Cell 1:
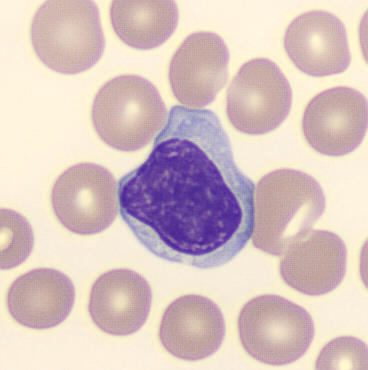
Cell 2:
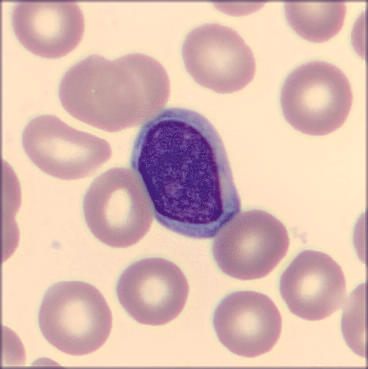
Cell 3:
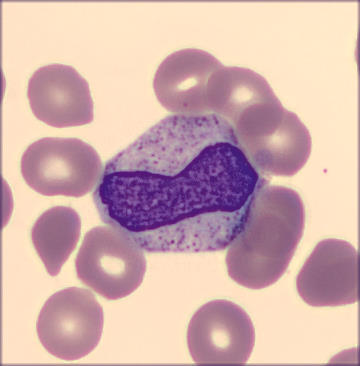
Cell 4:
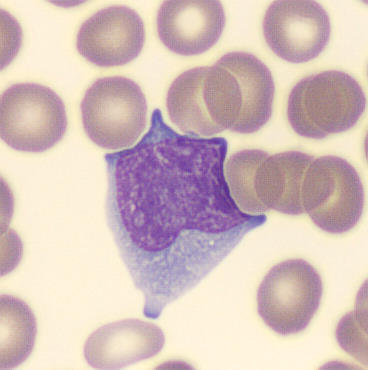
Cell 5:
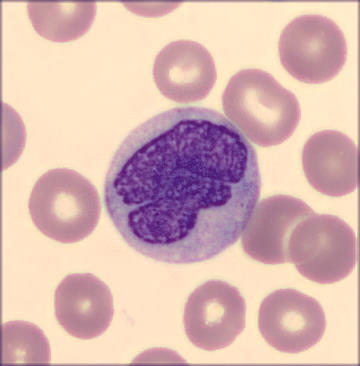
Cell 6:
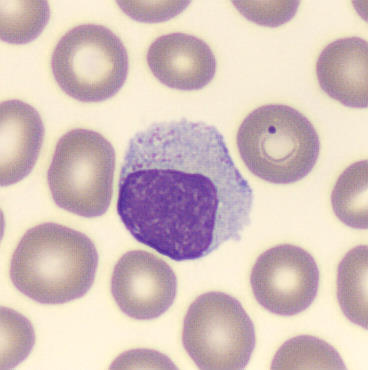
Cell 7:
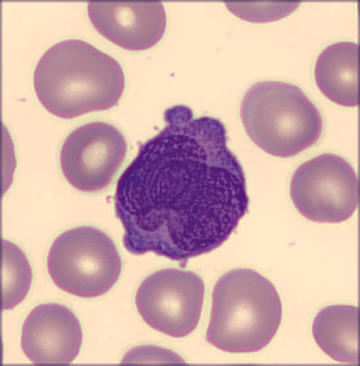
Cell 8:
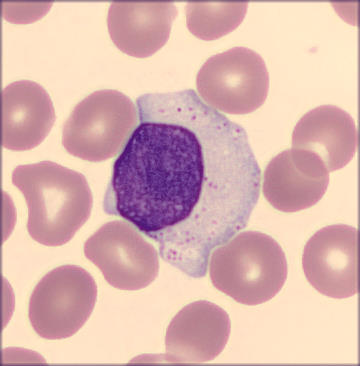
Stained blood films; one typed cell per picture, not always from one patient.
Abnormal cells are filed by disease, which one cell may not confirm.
Cell 1: hyperbasophilic/activated lymphocyte
Cell 2: lymphocyte
Cell 3: metamyelocyte
Cell 4: hyperbasophilic/activated lymphocyte
Cell 5: monocyte
Cell 6: large granular lymphocyte
Cell 7: acute promyelocytic leukemia (AML-M3) cell
Cell 8: large granular lymphocyte